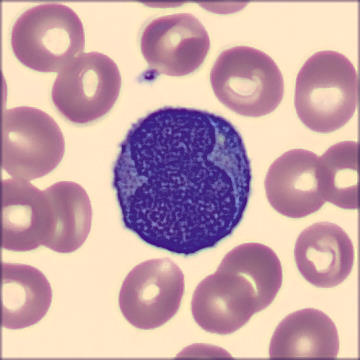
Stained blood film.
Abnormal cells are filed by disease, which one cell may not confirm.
This is an acute promyelocytic leukemia (AML-M3) cell.